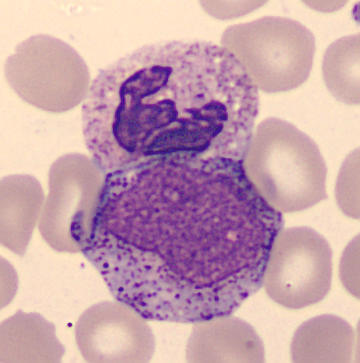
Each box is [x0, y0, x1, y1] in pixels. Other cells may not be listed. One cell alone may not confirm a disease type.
Peripheral blood smear.
[78, 144, 278, 363]: promyelocyte